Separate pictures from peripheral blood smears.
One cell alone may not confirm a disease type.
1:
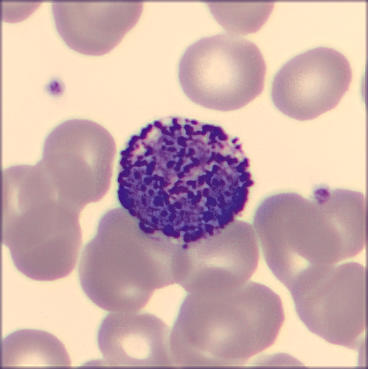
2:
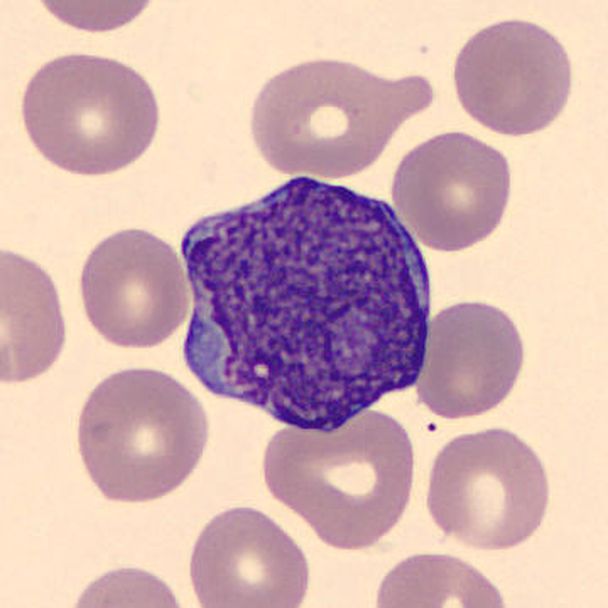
1: basophil
2: lymphoblast